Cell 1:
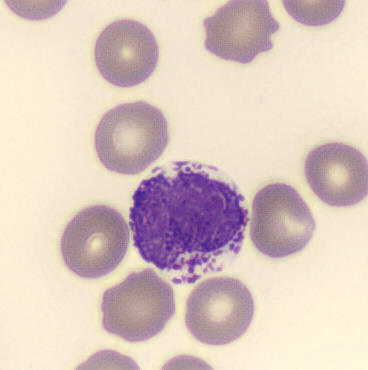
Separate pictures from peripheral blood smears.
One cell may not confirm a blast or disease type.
Basophil.
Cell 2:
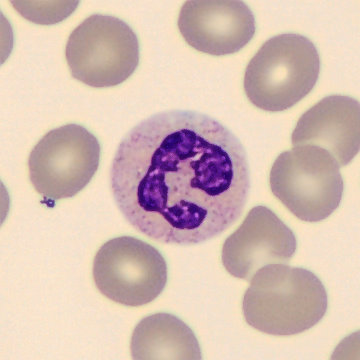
Neutrophil.